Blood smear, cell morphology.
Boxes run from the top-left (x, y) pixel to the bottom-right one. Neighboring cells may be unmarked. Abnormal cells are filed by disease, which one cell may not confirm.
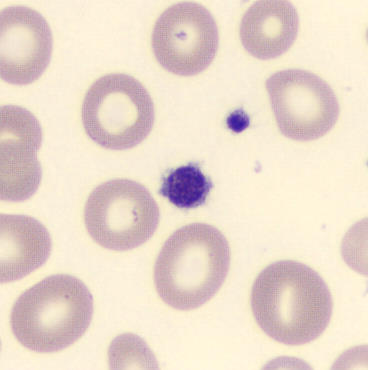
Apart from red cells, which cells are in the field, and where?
Giant platelet: (148, 152) to (228, 212)